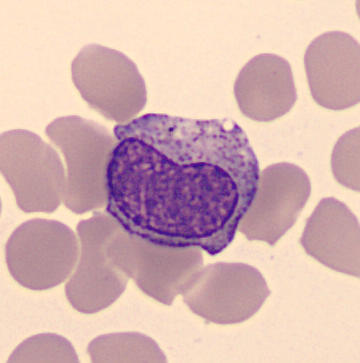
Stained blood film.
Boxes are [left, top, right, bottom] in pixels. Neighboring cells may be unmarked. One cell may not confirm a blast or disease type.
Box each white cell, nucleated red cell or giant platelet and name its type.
Myelocyte: [101, 111, 260, 256]